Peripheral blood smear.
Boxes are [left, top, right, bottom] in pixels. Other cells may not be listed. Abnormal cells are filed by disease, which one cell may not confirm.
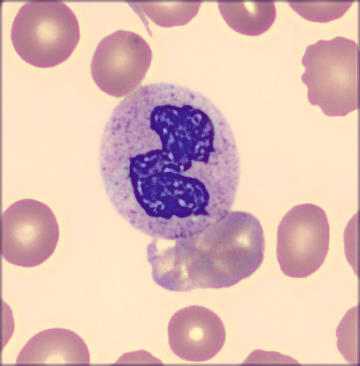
[96, 81, 241, 242]: neutrophil